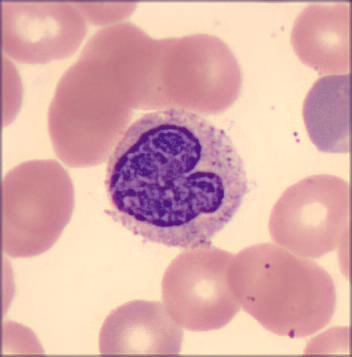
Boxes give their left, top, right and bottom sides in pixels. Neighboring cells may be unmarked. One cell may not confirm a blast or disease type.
Blood smear, cell morphology.
Eosinophil: left=103, top=105, right=247, bottom=249